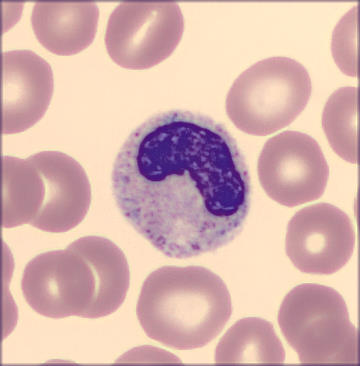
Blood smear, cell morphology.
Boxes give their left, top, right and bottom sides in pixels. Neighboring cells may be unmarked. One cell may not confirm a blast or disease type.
left=111, top=106, right=251, bottom=258: neutrophil